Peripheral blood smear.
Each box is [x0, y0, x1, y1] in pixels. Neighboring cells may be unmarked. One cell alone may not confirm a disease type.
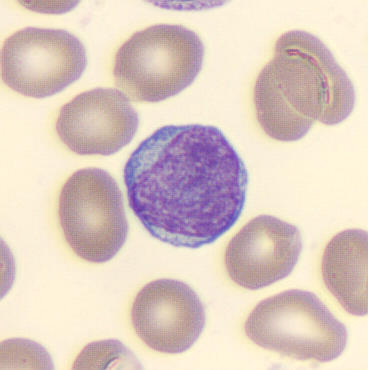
Chronic lymphocytic leukemia cell: [121, 0, 254, 13]
Chronic lymphocytic leukemia cell: [122, 120, 252, 250]